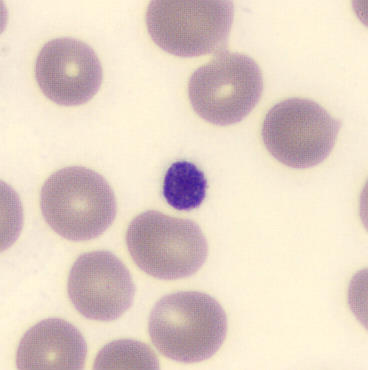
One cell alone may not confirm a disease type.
Microscope photo of a blood film.
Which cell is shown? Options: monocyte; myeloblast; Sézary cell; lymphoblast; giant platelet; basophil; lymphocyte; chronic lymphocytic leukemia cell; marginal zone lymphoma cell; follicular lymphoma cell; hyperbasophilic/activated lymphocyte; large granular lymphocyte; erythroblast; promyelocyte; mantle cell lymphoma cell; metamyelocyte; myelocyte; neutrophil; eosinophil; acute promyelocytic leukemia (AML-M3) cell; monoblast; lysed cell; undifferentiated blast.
Giant platelet.